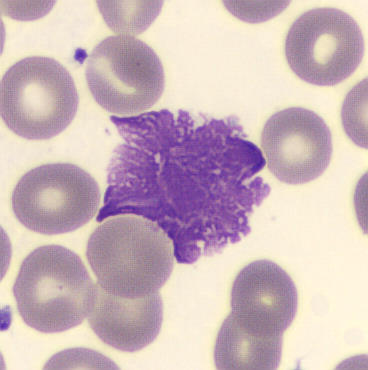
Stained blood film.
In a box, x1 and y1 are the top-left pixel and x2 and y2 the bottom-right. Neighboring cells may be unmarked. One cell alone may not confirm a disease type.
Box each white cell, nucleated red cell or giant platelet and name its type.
Lysed cell: x1=97 y1=103 x2=268 y2=263